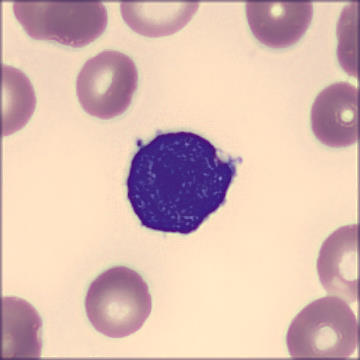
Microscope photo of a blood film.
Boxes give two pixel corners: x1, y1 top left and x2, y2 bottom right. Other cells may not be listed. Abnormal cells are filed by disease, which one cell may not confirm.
x1=125 y1=129 x2=237 y2=235: undifferentiated blast